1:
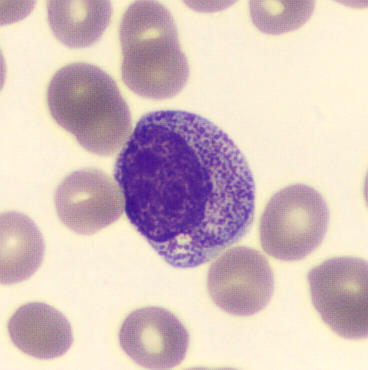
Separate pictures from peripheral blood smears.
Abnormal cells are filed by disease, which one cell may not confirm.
Myelocyte.
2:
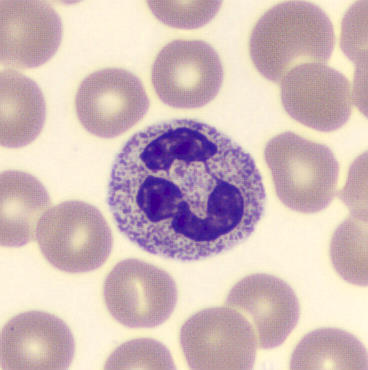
Neutrophil.